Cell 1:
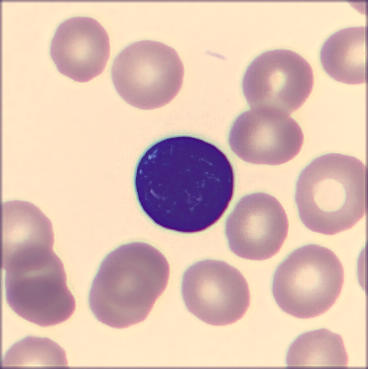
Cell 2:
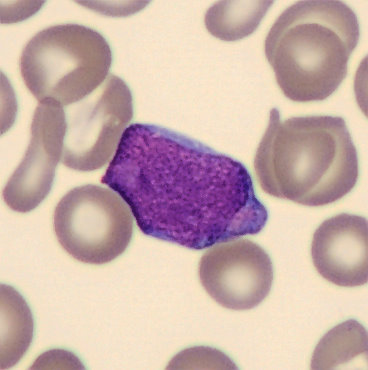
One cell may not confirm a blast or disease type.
Stained blood films; one typed cell per picture, not always from one patient.
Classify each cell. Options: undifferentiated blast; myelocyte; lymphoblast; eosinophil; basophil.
Cell 1: lymphoblast
Cell 2: undifferentiated blast